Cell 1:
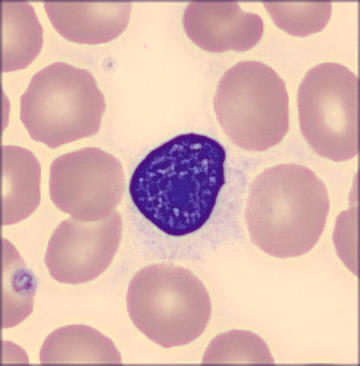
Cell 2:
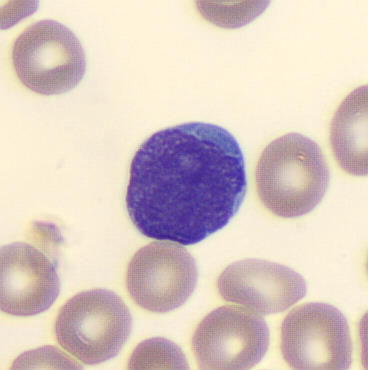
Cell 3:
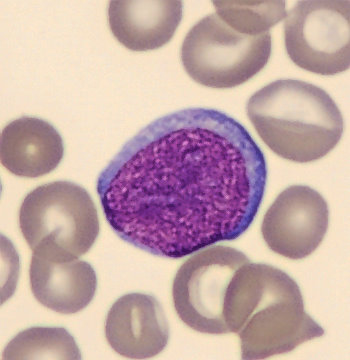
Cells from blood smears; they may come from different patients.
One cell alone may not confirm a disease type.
Cell 1: lysed cell
Cell 2: undifferentiated blast
Cell 3: undifferentiated blast